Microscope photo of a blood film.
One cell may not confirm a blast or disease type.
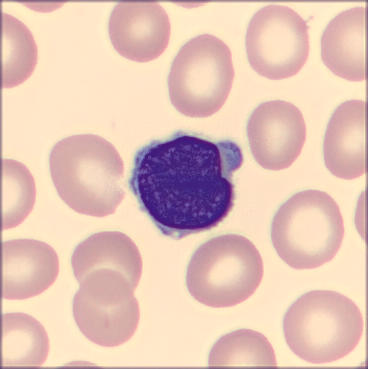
Cell type: Sézary cell.